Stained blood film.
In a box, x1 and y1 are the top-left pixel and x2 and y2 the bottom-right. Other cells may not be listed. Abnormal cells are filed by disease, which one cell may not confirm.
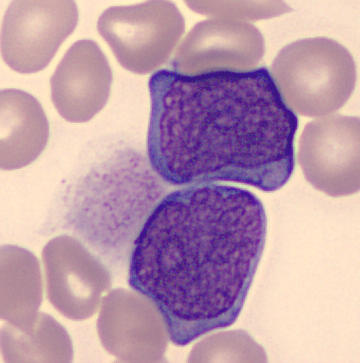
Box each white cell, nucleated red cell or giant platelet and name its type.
Myeloblast: x1=129 y1=183 x2=269 y2=344
Myeloblast: x1=146 y1=59 x2=299 y2=198